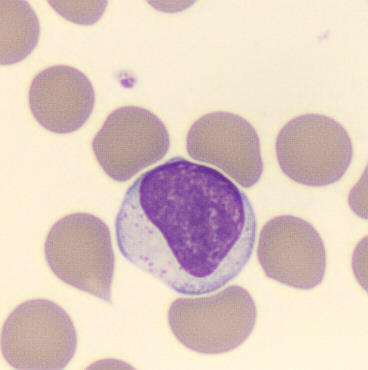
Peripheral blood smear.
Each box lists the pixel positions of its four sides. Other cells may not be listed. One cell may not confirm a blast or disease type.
left=112, top=155, right=258, bottom=298: large granular lymphocyte